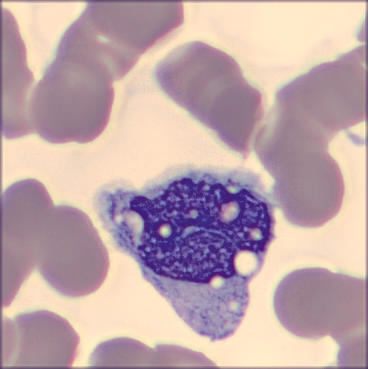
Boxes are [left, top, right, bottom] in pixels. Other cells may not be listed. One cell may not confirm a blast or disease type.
Peripheral blood smear.
Monocyte: [96, 163, 278, 343]